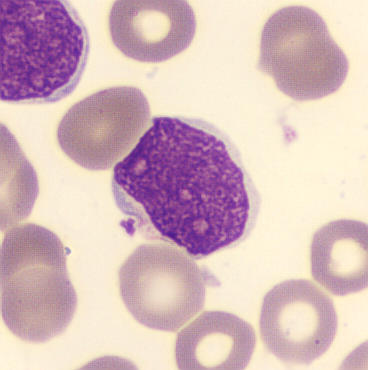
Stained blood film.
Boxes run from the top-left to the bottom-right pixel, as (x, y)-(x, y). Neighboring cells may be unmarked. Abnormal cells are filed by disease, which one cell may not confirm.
Myeloblast: (0, 0)-(77, 110)
Myeloblast: (109, 115)-(259, 260)